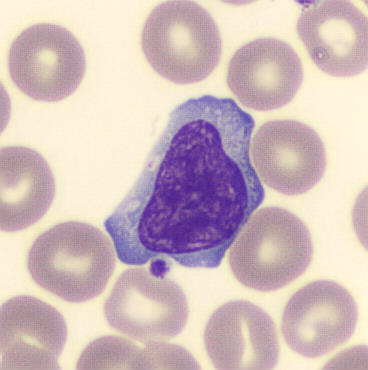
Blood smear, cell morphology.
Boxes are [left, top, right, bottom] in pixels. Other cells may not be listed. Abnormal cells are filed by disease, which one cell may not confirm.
Hyperbasophilic/activated lymphocyte: [104, 92, 267, 274]